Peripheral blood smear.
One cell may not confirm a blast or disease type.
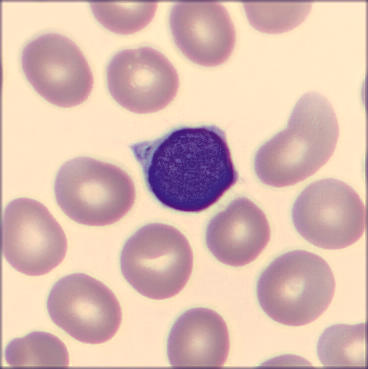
Follicular lymphoma cell.